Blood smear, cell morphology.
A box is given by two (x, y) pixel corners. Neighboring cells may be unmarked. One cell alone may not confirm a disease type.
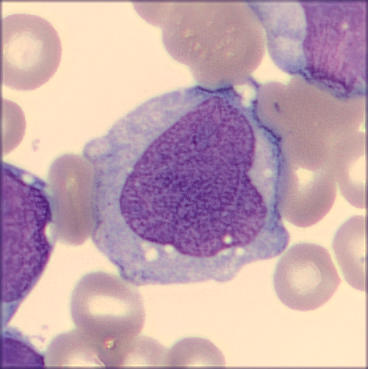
Monoblast: (83, 76)-(289, 289)